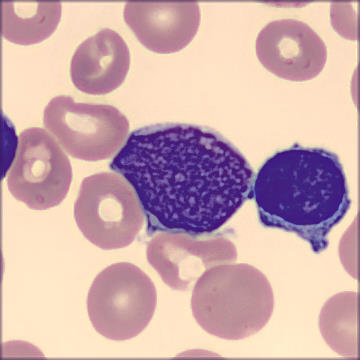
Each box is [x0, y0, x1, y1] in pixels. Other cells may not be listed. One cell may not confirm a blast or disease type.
Microscope photo of a blood film.
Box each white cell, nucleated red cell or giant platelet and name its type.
Undifferentiated blast: [113, 120, 253, 237]
Lymphocyte: [252, 142, 333, 241]